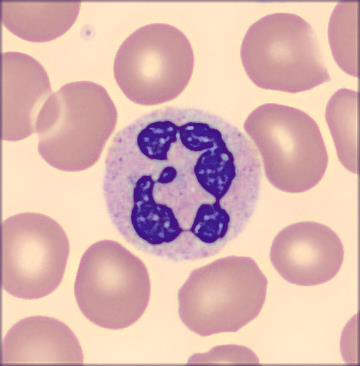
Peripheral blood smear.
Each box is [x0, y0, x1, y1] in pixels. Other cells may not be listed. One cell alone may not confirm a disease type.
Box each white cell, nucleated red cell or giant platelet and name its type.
Neutrophil: [100, 104, 261, 263]